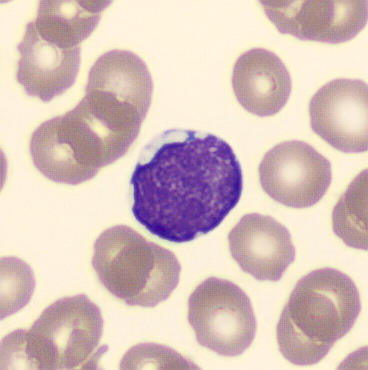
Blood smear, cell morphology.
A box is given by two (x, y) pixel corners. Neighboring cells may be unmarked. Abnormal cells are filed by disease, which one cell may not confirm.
(128, 125)-(244, 243): lymphoblast